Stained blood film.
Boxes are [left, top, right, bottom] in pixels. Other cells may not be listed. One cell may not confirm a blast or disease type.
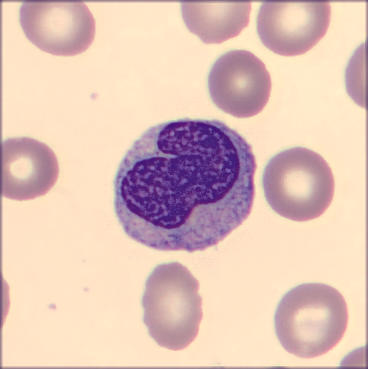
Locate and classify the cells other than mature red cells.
Monocyte: [112, 116, 258, 255]